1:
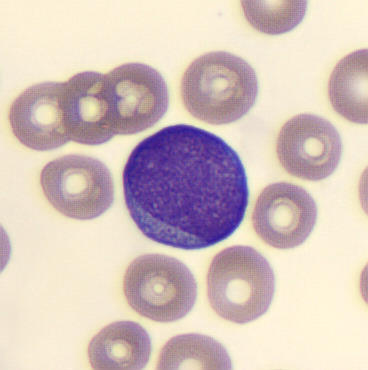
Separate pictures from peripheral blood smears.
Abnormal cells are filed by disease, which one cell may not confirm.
Myeloblast.
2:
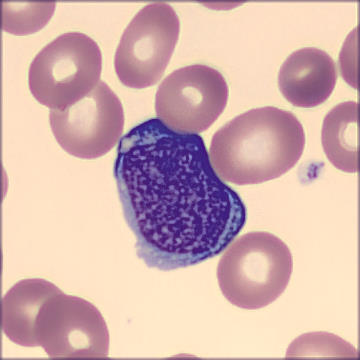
Undifferentiated blast.